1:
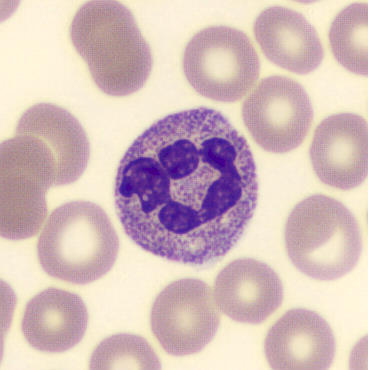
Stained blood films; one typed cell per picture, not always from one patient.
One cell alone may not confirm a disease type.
Neutrophil.
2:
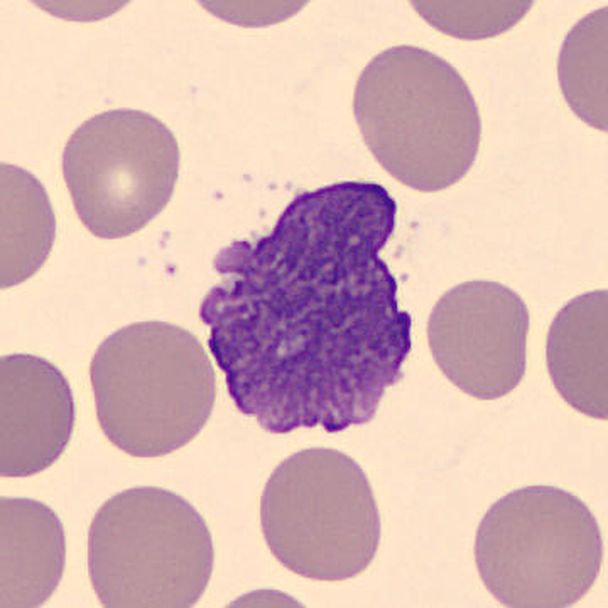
Lysed cell.